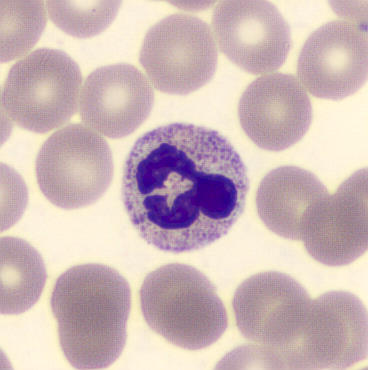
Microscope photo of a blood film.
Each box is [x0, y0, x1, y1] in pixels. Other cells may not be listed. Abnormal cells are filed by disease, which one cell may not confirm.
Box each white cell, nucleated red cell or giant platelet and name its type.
Neutrophil: [120, 119, 251, 256]